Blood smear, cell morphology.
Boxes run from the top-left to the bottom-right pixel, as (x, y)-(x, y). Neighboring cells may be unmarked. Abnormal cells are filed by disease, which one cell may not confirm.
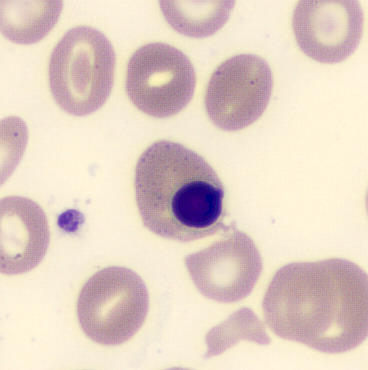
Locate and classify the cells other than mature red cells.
Erythroblast: (131, 137)-(228, 243)